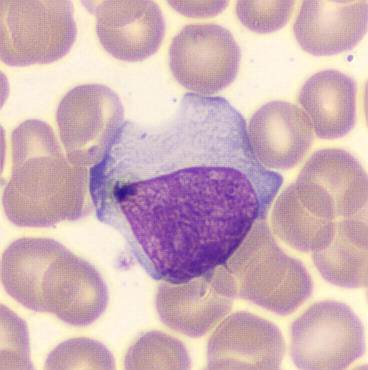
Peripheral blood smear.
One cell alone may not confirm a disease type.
This is a hyperbasophilic/activated lymphocyte.